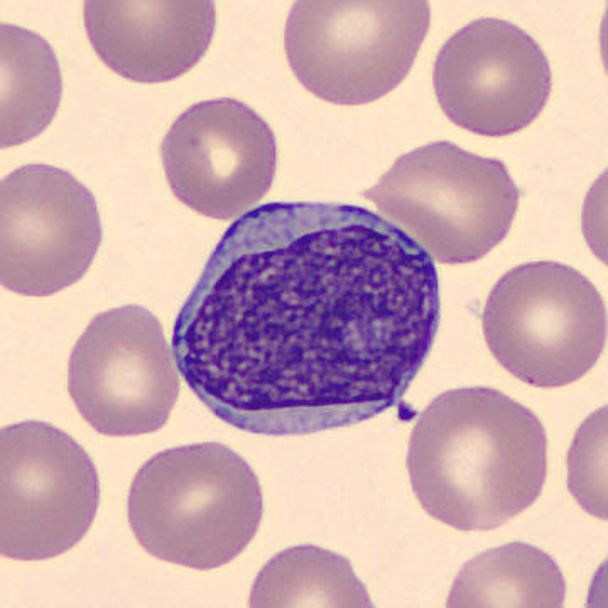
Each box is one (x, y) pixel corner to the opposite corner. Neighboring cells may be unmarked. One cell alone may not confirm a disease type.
Blood smear, cell morphology.
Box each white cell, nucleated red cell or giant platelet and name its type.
Lymphocyte: (166, 196) to (441, 440)